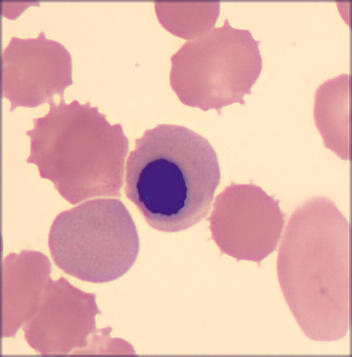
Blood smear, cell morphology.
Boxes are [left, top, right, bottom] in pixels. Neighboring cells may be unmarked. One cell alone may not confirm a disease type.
Erythroblast: [126, 123, 221, 233]